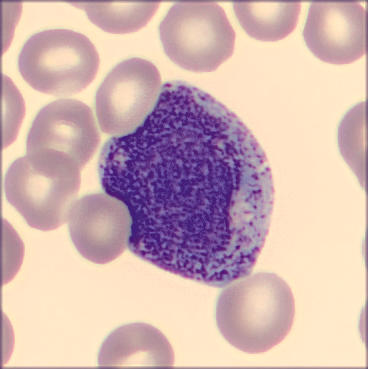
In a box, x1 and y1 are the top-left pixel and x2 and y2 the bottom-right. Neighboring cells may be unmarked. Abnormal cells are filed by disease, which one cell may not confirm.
Blood smear, cell morphology.
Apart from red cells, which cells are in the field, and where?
Myelocyte: x1=97 y1=78 x2=275 y2=287